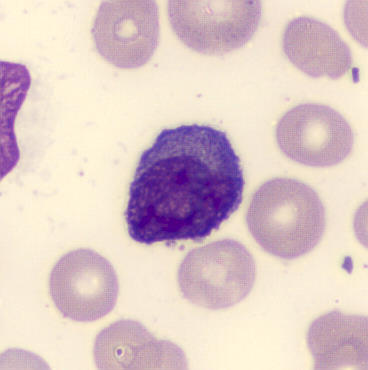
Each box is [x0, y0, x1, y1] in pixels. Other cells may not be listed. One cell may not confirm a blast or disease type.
Blood smear, cell morphology.
Lymphoblast: [123, 120, 247, 249]